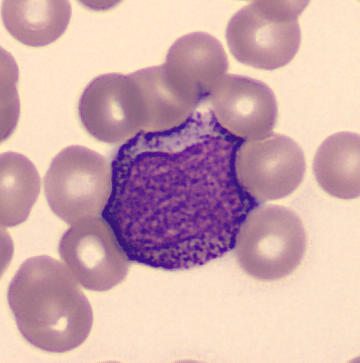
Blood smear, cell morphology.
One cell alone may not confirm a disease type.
Promyelocyte.